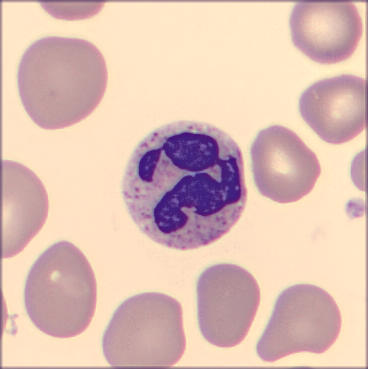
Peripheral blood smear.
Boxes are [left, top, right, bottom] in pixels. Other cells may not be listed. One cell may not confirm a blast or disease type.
[121, 119, 248, 251]: neutrophil